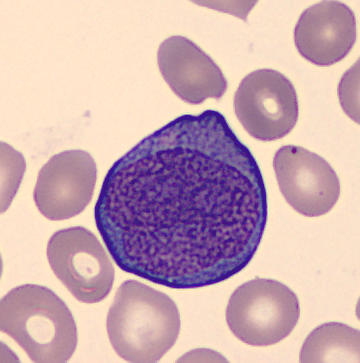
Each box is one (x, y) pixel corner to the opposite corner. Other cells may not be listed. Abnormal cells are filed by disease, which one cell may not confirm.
Blood smear, cell morphology.
Myeloblast: (93, 109) to (267, 289)